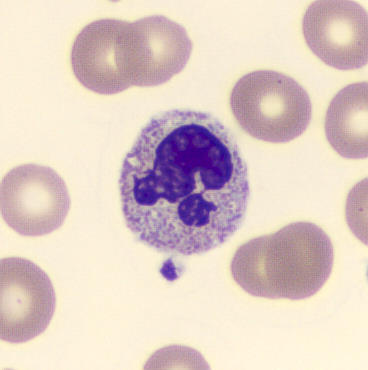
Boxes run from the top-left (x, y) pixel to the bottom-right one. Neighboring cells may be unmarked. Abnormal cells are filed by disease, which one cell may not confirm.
Microscope photo of a blood film.
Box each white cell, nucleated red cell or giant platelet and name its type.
Neutrophil: (116, 105) to (253, 257)